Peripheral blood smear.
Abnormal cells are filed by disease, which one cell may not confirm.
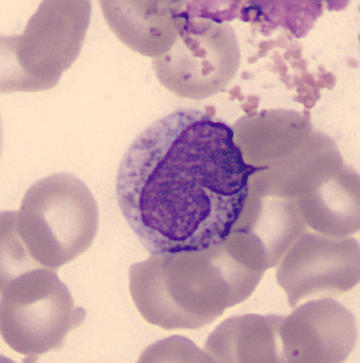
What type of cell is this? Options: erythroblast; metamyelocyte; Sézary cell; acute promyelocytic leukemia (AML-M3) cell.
The cell is a metamyelocyte.